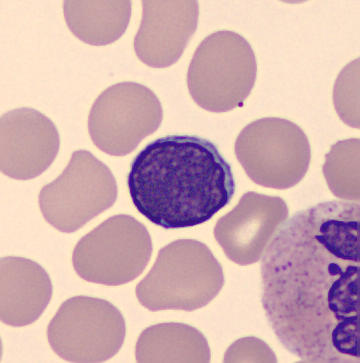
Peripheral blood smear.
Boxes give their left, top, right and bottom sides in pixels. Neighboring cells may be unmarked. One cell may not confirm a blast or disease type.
left=135, top=133, right=233, bottom=234: lymphoblast